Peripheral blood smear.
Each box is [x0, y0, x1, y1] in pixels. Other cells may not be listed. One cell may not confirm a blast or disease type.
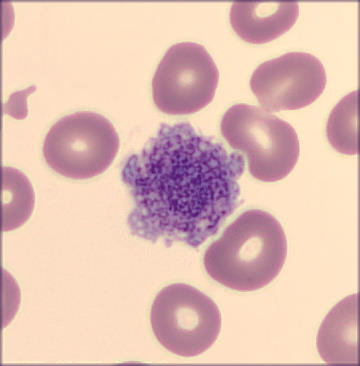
[120, 121, 243, 249]: giant platelet